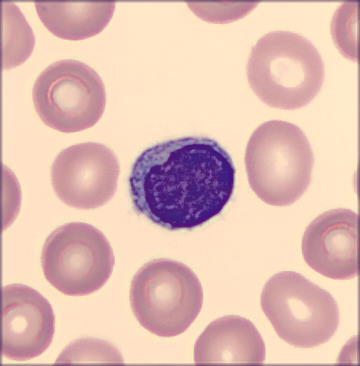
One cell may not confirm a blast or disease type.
Microscope photo of a blood film.
The cell is a lymphocyte.